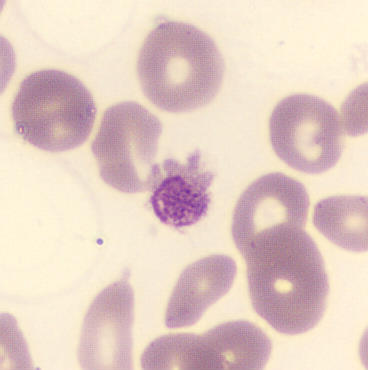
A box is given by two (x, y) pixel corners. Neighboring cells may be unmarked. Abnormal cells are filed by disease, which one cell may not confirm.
Blood smear, cell morphology.
Giant platelet: (144, 156)-(214, 231)